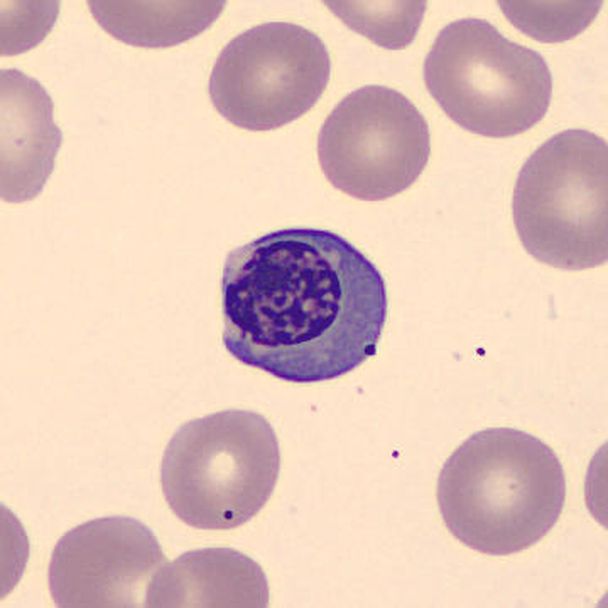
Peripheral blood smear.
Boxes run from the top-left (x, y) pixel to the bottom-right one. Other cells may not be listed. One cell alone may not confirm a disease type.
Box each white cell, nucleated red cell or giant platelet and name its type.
Erythroblast: (216, 222) to (391, 386)